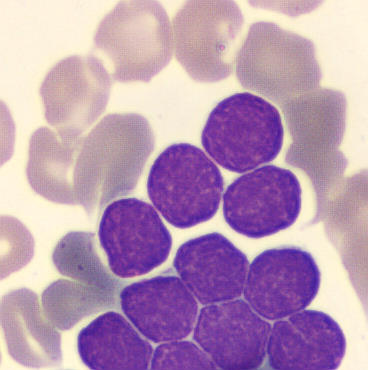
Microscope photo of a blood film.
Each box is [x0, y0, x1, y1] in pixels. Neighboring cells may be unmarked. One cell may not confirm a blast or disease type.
[95, 195, 171, 278]: follicular lymphoma cell
[198, 91, 285, 171]: follicular lymphoma cell
[223, 163, 300, 238]: follicular lymphoma cell
[239, 235, 321, 312]: follicular lymphoma cell
4 cells are marked: follicular lymphoma cell (4).